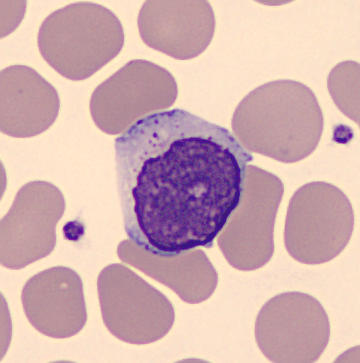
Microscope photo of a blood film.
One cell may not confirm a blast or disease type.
The cell is a large granular lymphocyte.